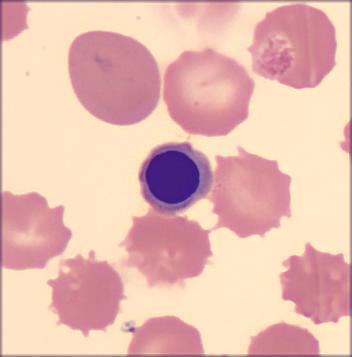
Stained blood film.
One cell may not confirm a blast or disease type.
Cell type: erythroblast.